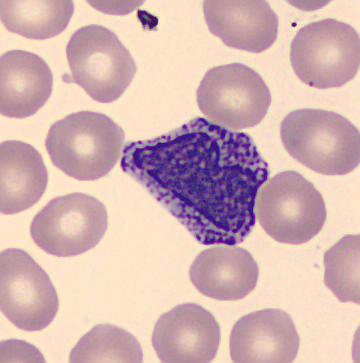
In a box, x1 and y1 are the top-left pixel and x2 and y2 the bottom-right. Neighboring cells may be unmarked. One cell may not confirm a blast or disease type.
Microscope photo of a blood film.
Metamyelocyte: x1=120 y1=115 x2=268 y2=247